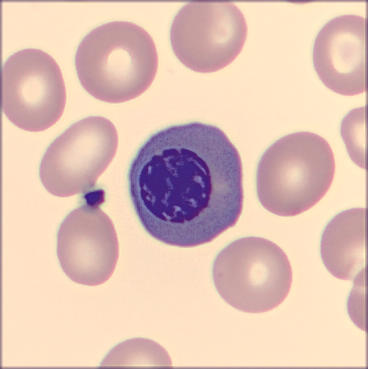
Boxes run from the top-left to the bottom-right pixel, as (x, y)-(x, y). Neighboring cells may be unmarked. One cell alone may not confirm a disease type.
Peripheral blood smear.
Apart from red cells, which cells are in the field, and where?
Erythroblast: (127, 120)-(244, 248)